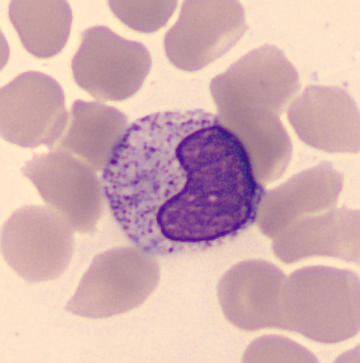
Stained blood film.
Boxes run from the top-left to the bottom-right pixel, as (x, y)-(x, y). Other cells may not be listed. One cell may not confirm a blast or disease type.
(99, 107)-(264, 258): metamyelocyte